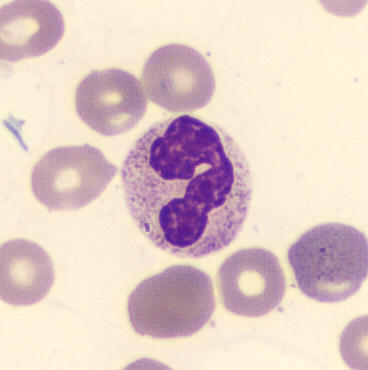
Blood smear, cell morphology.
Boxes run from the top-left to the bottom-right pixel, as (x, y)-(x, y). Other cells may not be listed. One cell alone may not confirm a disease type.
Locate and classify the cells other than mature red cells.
Neutrophil: (120, 112)-(256, 263)